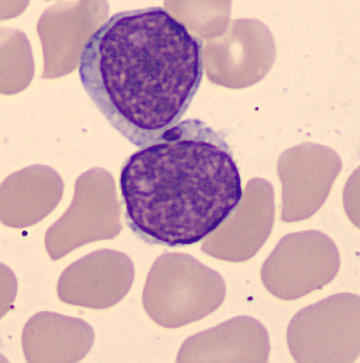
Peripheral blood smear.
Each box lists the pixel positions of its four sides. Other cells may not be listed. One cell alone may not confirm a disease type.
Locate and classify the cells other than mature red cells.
Mantle cell lymphoma cell: left=78, top=5, right=204, bottom=146
Mantle cell lymphoma cell: left=118, top=118, right=244, bottom=248